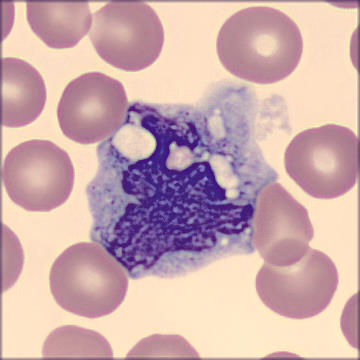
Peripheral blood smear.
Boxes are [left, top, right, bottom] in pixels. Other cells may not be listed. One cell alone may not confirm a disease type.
Monocyte: [84, 99, 270, 281]